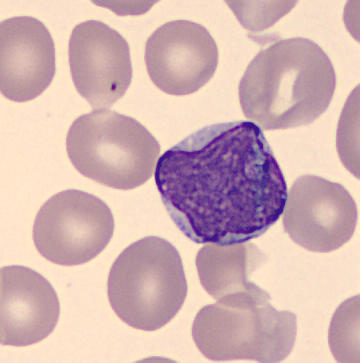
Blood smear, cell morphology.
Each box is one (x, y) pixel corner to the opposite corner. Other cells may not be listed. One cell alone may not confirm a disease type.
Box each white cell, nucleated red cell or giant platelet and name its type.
Mantle cell lymphoma cell: (154, 118) to (289, 249)